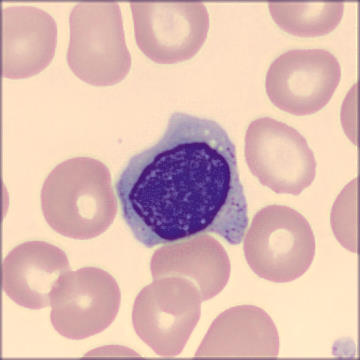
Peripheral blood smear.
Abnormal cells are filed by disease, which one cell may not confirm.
Large granular lymphocyte.